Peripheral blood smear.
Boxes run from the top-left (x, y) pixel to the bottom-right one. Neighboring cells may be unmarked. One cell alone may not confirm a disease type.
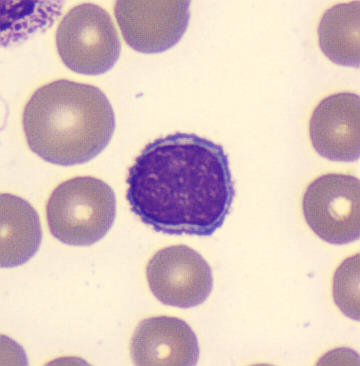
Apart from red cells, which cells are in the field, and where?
Lymphocyte: (124, 130) to (237, 238)